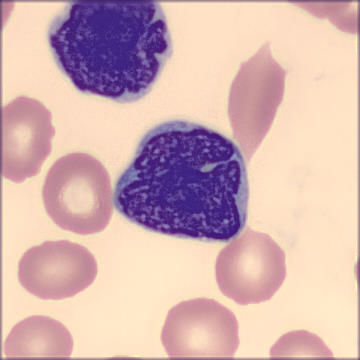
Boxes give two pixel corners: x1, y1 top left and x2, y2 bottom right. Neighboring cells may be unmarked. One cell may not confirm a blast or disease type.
Stained blood film.
x1=35 y1=0 x2=165 y2=98: undifferentiated blast
x1=113 y1=117 x2=252 y2=244: undifferentiated blast